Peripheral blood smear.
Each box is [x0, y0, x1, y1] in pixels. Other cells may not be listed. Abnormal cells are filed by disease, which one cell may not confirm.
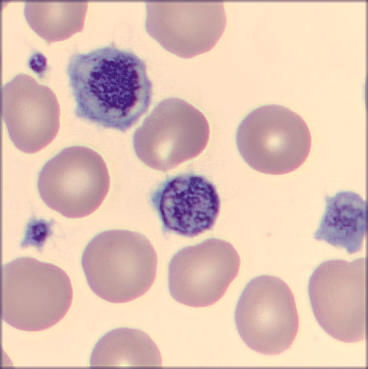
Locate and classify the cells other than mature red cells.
Giant platelet: [66, 46, 152, 131]